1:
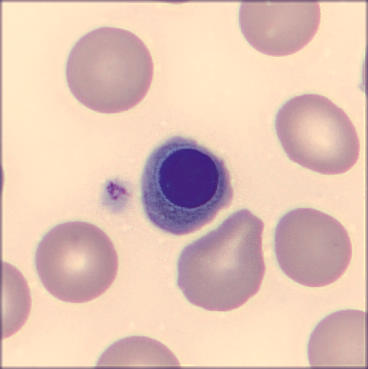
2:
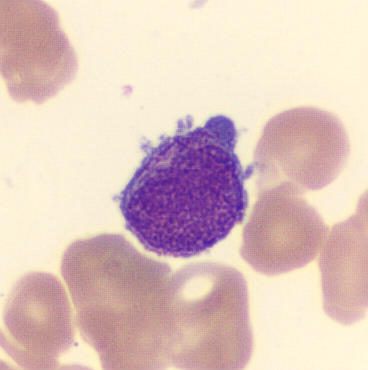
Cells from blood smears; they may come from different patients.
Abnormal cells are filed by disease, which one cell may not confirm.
1: erythroblast
2: acute promyelocytic leukemia (AML-M3) cell